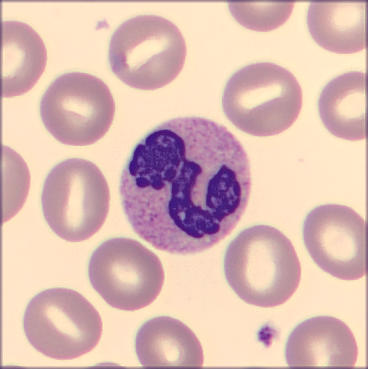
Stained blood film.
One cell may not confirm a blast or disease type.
The cell is a neutrophil.